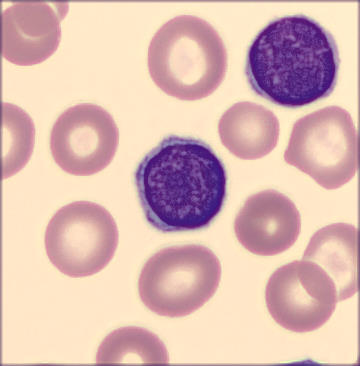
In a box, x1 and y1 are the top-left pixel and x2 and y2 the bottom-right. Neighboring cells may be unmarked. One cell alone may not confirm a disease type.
Peripheral blood smear.
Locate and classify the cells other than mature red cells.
Chronic lymphocytic leukemia cell: x1=132 y1=133 x2=228 y2=235
Chronic lymphocytic leukemia cell: x1=243 y1=13 x2=341 y2=107